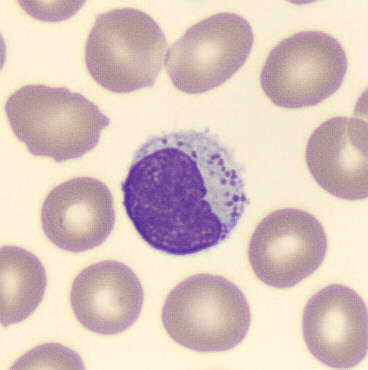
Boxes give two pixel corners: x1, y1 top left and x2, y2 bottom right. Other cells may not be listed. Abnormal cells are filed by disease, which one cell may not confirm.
Peripheral blood smear.
Large granular lymphocyte: x1=118 y1=125 x2=247 y2=259